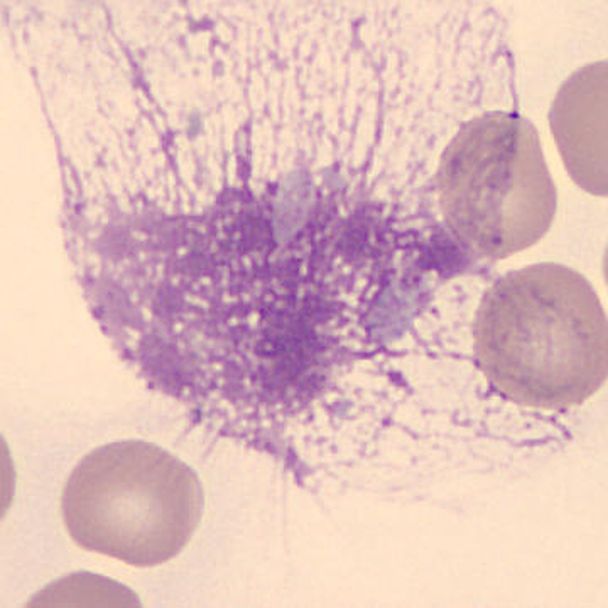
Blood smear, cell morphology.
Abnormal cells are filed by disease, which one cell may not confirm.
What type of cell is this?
Lysed cell.